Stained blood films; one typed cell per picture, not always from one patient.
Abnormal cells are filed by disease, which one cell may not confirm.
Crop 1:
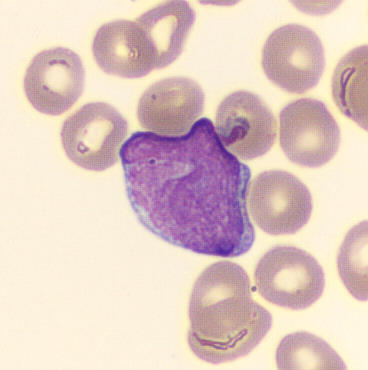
Acute promyelocytic leukemia (AML-M3) cell.
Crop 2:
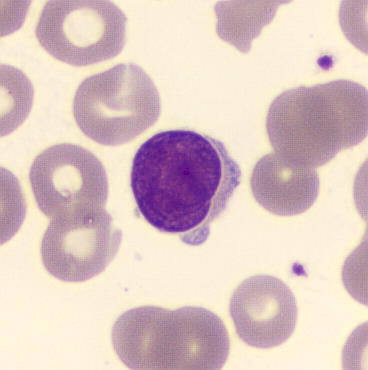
Sézary cell.
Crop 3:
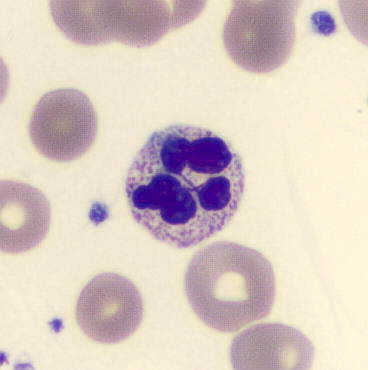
Neutrophil.